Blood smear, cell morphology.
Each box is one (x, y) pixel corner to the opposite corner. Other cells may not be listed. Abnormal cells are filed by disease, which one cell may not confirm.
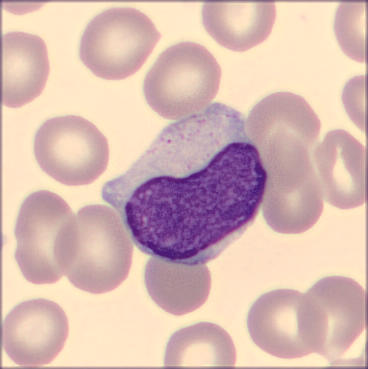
Large granular lymphocyte: (103, 103) to (270, 267)